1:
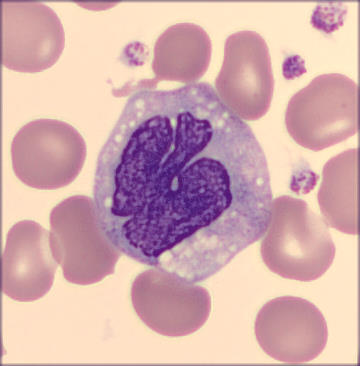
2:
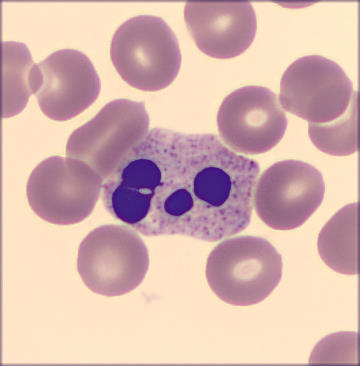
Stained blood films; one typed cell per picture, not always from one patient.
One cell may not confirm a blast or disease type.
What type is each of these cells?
1: monocyte
2: neutrophil